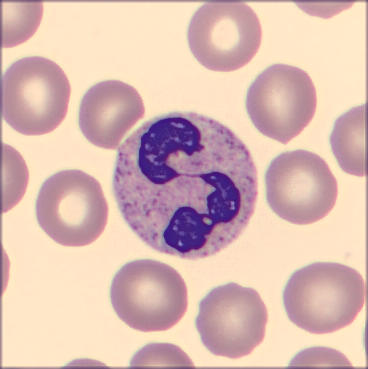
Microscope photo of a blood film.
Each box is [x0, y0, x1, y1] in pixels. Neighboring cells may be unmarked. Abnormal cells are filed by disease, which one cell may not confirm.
Neutrophil: [111, 109, 259, 261]